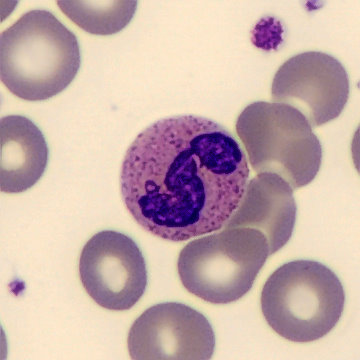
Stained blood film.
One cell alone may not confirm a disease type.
Neutrophil.